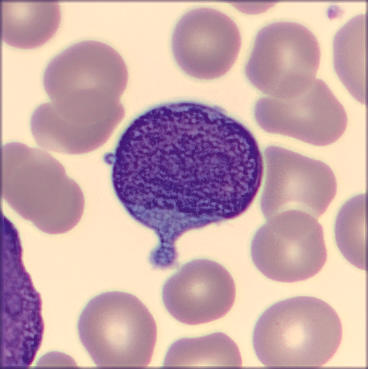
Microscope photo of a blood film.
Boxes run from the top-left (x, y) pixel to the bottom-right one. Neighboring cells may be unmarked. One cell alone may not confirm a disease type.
(108, 99) to (264, 259): myeloblast